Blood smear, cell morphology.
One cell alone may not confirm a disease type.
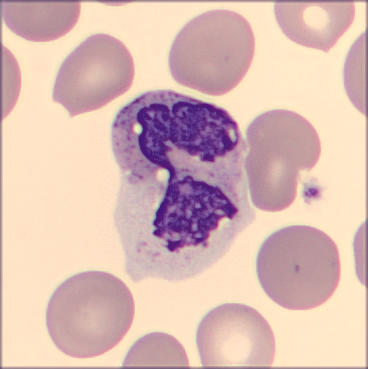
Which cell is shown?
The cell is a neutrophil.